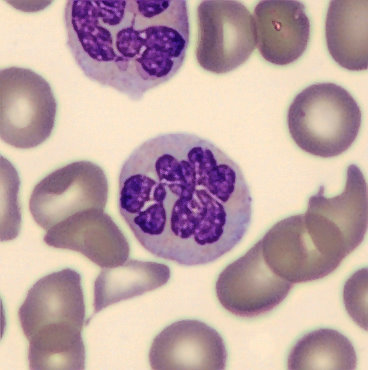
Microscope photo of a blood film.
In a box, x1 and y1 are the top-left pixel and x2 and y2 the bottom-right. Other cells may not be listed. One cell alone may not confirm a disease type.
x1=63 y1=0 x2=191 y2=100: neutrophil
x1=114 y1=127 x2=255 y2=268: neutrophil